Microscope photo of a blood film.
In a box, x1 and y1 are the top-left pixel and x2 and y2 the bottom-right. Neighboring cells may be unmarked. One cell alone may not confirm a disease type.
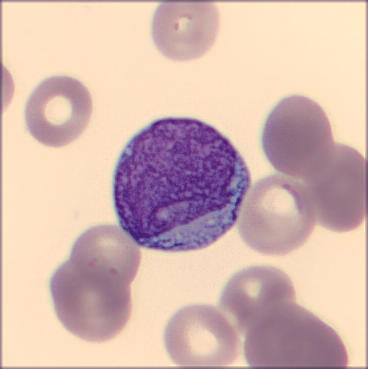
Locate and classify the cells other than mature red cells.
Myeloblast: x1=108 y1=115 x2=250 y2=255